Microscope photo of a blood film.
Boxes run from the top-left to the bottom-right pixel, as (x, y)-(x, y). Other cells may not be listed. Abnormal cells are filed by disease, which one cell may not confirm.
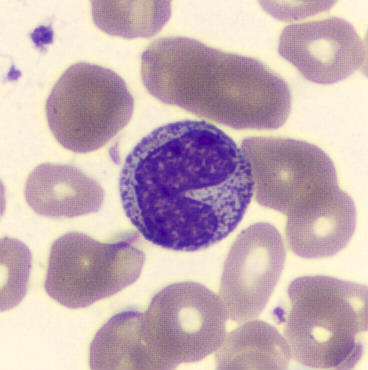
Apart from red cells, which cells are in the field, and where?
Metamyelocyte: (116, 118)-(256, 254)